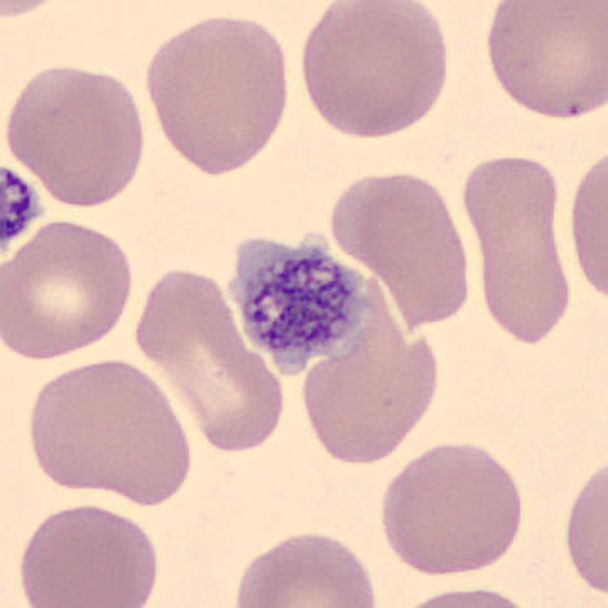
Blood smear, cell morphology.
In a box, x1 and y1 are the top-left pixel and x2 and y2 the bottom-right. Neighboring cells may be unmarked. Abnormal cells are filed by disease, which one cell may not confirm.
Giant platelet: x1=226 y1=236 x2=374 y2=373